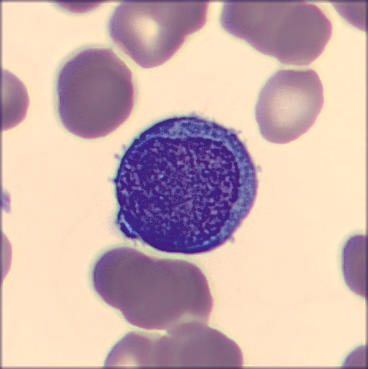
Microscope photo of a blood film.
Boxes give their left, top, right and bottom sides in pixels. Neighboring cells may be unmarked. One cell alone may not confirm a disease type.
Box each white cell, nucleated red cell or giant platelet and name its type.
Lymphoblast: left=110, top=108, right=259, bottom=256
Lymphoblast: left=331, top=341, right=366, bottom=368